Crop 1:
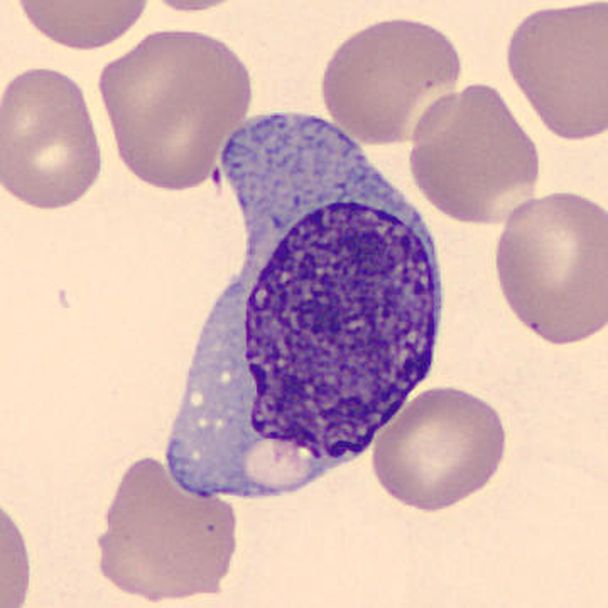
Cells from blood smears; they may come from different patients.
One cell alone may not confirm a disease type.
Monoblast.
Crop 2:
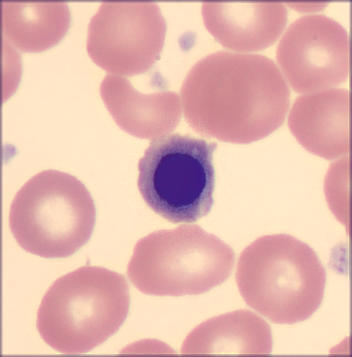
Erythroblast.
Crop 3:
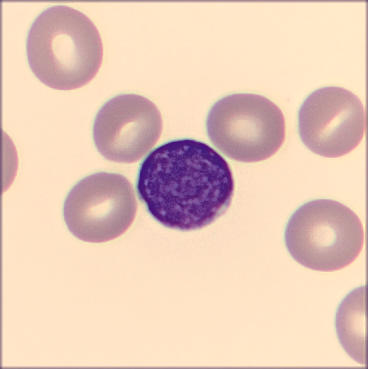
Lymphoblast.
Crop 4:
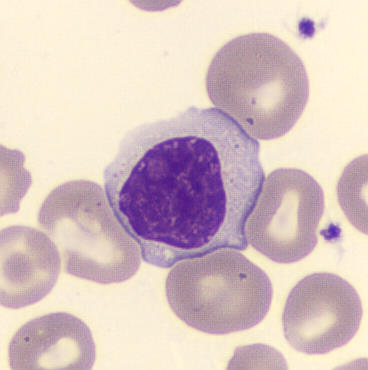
Hyperbasophilic/activated lymphocyte.
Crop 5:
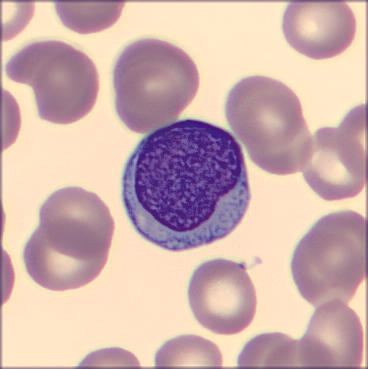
Lymphocyte.
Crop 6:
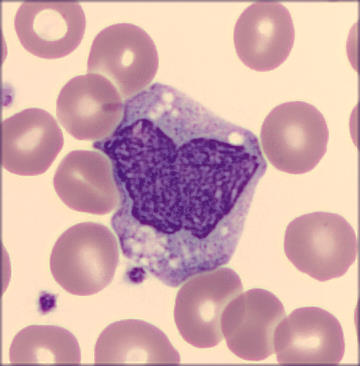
Monocyte.